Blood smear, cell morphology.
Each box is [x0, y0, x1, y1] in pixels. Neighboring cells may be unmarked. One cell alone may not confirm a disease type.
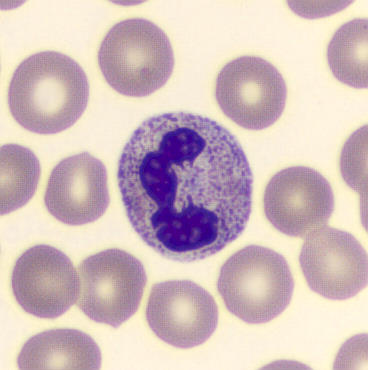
[114, 108, 257, 264]: neutrophil